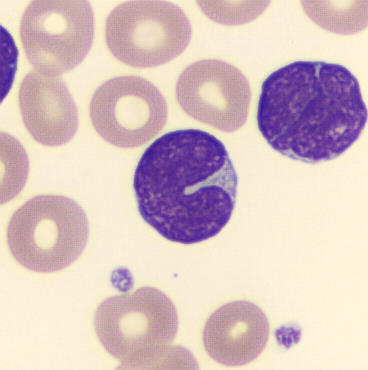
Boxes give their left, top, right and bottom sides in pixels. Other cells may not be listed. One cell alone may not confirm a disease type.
Microscope photo of a blood film.
Mantle cell lymphoma cell: left=132, top=126, right=240, bottom=245
Mantle cell lymphoma cell: left=254, top=59, right=365, bottom=165